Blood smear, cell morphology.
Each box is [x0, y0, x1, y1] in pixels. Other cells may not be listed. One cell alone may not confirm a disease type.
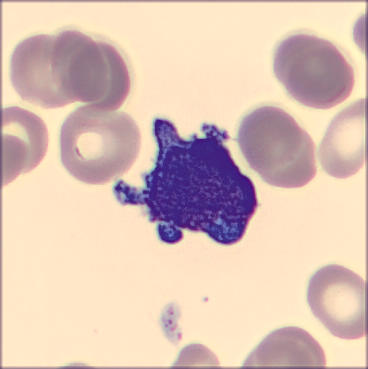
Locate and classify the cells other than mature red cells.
Acute promyelocytic leukemia (AML-M3) cell: [141, 119, 258, 245]